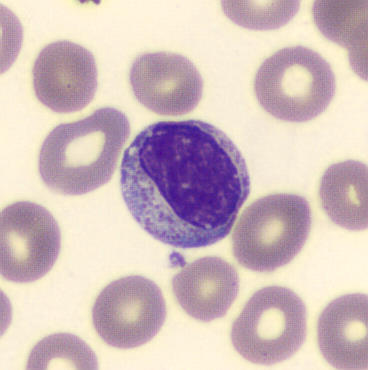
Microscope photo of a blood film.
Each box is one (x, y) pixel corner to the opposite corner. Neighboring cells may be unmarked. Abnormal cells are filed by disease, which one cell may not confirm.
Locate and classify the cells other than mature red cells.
Large granular lymphocyte: (117, 116) to (253, 250)